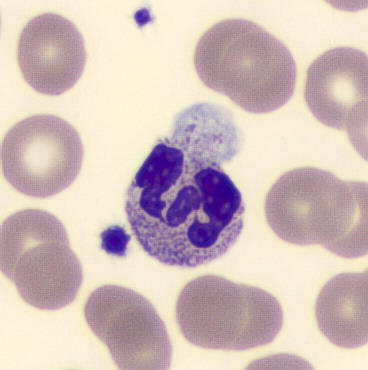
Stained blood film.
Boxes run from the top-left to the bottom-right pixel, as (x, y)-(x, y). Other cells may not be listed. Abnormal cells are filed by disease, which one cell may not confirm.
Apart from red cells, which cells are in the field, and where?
Neutrophil: (124, 107)-(248, 271)